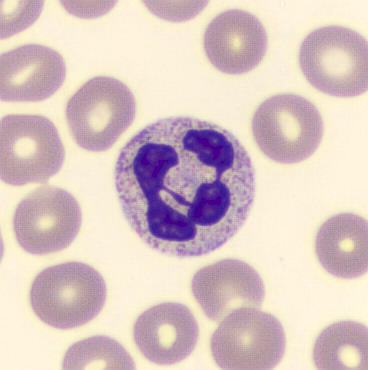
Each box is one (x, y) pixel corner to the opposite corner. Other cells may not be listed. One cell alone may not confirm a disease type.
Stained blood film.
Neutrophil: (112, 111) to (259, 261)